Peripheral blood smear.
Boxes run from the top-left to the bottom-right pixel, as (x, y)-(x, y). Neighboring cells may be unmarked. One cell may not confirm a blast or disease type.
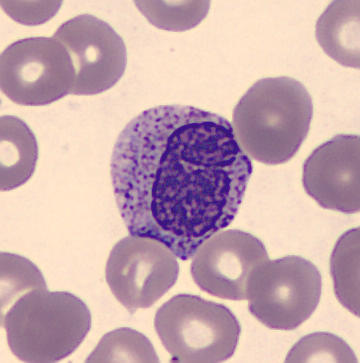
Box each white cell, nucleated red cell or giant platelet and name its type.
Metamyelocyte: (109, 103)-(252, 260)